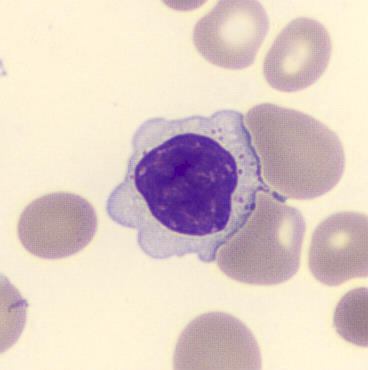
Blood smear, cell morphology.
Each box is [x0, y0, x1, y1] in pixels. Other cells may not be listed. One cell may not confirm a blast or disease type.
[105, 111, 259, 263]: large granular lymphocyte